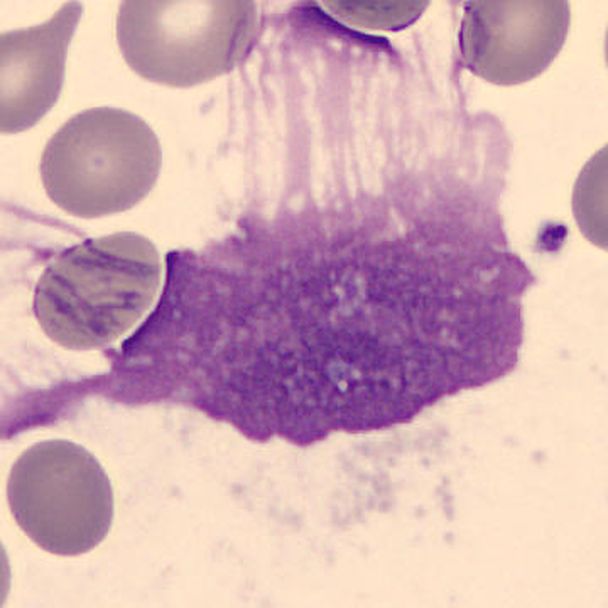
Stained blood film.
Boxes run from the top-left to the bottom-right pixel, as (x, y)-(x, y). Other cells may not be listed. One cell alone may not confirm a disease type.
(91, 141)-(507, 473): lysed cell